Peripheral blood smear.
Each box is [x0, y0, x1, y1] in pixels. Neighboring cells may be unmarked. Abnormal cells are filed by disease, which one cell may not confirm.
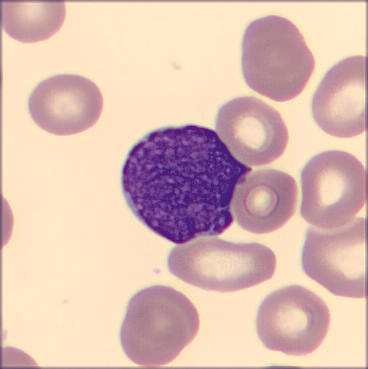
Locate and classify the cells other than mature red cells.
Lymphoblast: [120, 122, 247, 246]